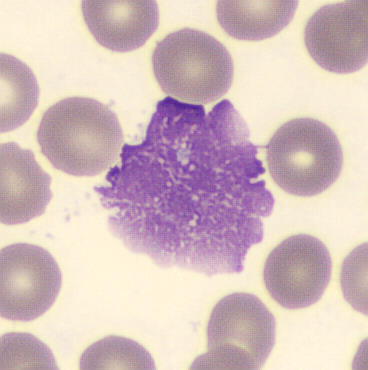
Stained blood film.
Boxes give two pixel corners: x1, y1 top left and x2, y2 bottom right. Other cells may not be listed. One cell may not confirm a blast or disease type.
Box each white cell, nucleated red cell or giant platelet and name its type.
Lysed cell: x1=93 y1=92 x2=275 y2=278